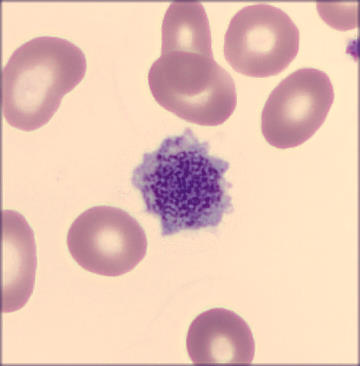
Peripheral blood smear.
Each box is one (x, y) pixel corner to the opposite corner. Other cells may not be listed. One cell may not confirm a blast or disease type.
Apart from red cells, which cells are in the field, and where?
Giant platelet: (132, 130) to (232, 237)